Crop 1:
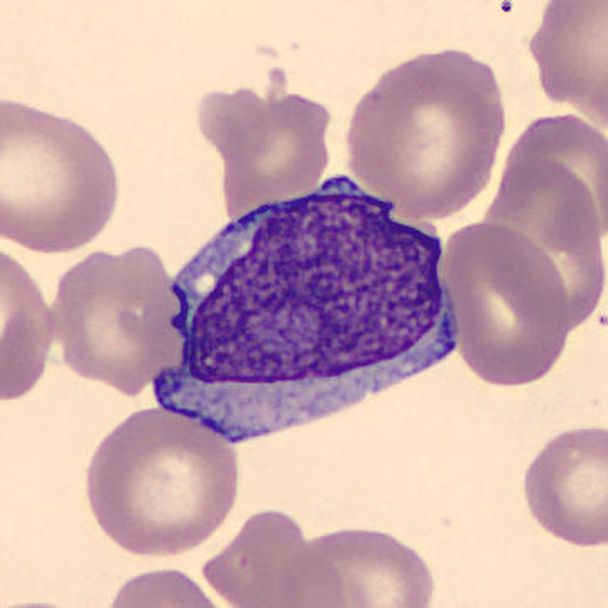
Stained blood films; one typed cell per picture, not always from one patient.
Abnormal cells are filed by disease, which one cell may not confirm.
Myeloblast.
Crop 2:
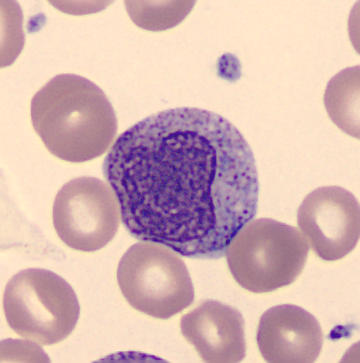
Myelocyte.